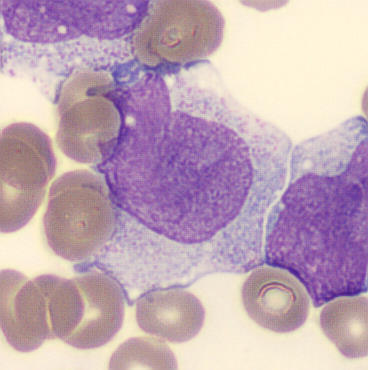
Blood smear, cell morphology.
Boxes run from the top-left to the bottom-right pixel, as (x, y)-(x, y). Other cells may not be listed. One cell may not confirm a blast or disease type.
Monoblast: (87, 43)-(277, 278)
Lymphoblast: (253, 94)-(368, 326)